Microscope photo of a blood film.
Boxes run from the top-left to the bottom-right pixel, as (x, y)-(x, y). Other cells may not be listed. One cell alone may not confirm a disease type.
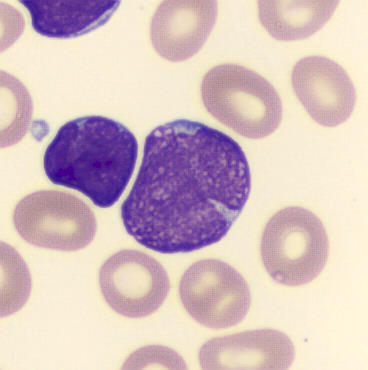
Mantle cell lymphoma cell: (40, 98)-(120, 197)
Mantle cell lymphoma cell: (121, 116)-(255, 257)